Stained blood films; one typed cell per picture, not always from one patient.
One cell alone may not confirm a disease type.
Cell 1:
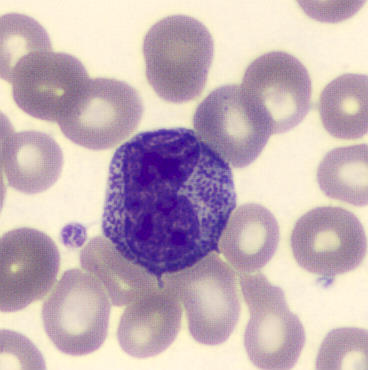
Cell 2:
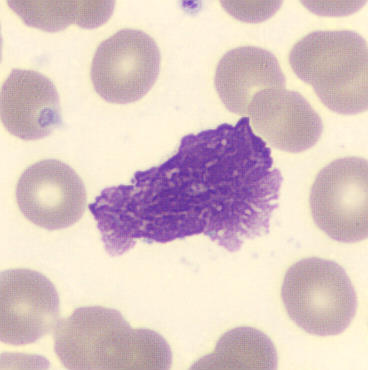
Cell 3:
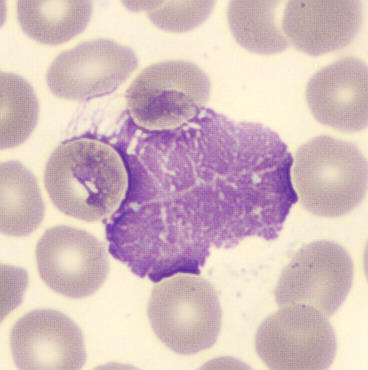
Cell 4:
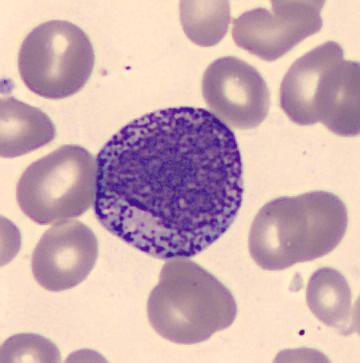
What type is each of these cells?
Cell 1: metamyelocyte
Cell 2: lysed cell
Cell 3: lysed cell
Cell 4: promyelocyte